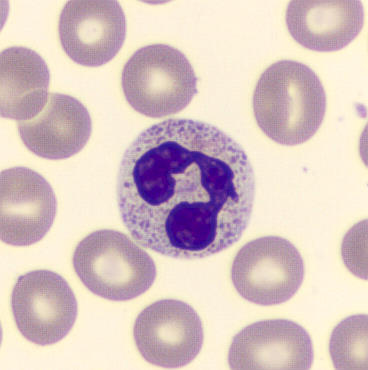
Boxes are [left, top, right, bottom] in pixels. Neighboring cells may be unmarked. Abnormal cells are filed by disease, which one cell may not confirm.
Peripheral blood smear.
Neutrophil: [114, 115, 259, 262]